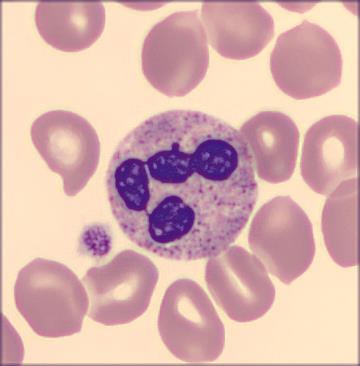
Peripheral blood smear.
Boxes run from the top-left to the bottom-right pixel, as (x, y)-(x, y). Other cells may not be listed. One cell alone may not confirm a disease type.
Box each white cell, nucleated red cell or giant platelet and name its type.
Neutrophil: (104, 108)-(258, 262)